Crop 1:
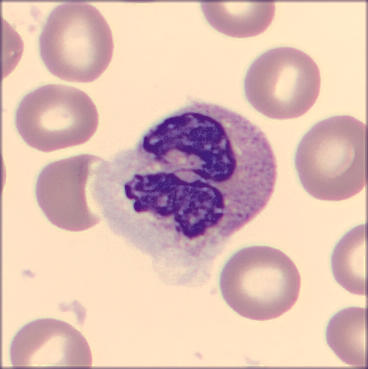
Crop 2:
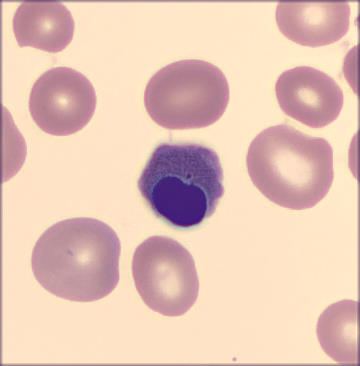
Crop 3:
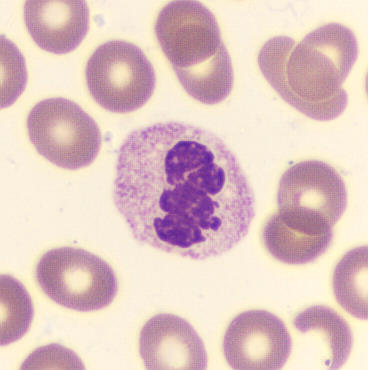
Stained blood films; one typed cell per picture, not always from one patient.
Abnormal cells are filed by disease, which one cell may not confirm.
Crop 1: neutrophil
Crop 2: erythroblast
Crop 3: neutrophil